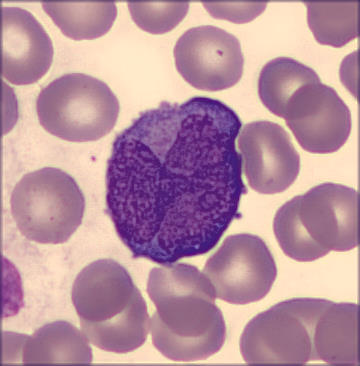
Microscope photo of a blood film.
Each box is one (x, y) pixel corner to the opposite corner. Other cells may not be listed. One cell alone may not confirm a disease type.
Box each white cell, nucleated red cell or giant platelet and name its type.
Acute promyelocytic leukemia (AML-M3) cell: (102, 96) to (246, 265)